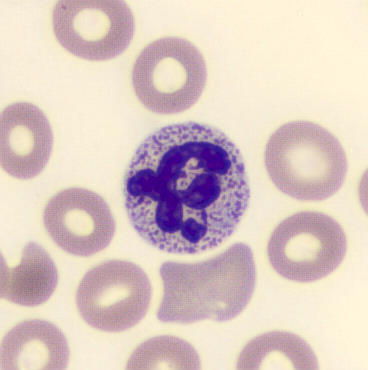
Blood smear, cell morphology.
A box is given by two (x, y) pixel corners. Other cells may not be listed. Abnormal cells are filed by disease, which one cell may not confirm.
Neutrophil: (121, 118)-(254, 260)